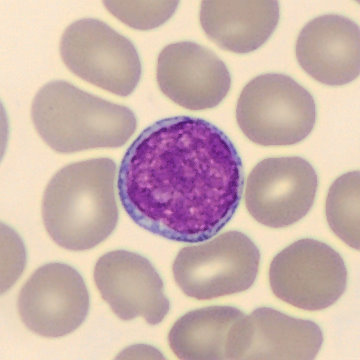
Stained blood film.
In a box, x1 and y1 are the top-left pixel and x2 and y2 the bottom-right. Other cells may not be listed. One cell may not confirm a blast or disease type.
x1=116 y1=111 x2=245 y2=246: chronic lymphocytic leukemia cell